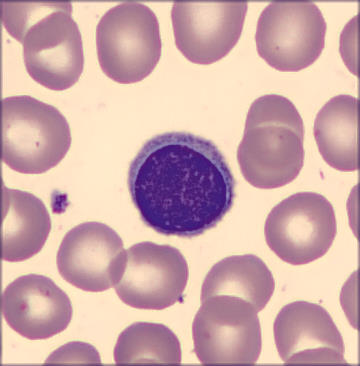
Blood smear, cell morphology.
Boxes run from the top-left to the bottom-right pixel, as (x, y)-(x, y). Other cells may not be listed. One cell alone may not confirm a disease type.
Large granular lymphocyte: (126, 129)-(236, 238)